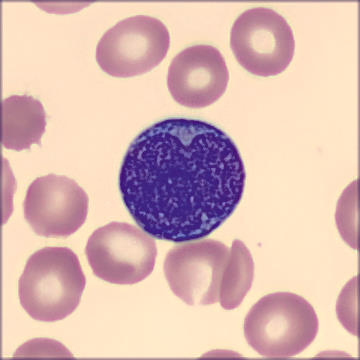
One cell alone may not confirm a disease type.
Stained blood film.
Acute promyelocytic leukemia (AML-M3) cell.